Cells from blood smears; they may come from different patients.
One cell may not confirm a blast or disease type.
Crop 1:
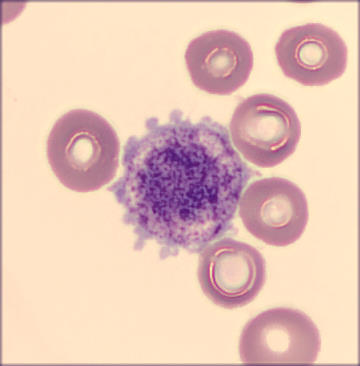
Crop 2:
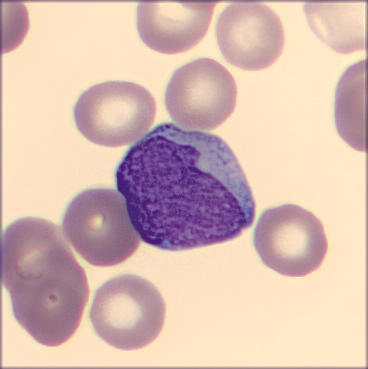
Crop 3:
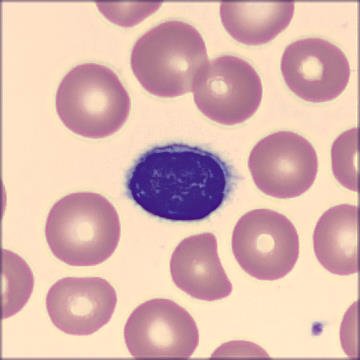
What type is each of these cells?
Crop 1: giant platelet
Crop 2: undifferentiated blast
Crop 3: chronic lymphocytic leukemia cell